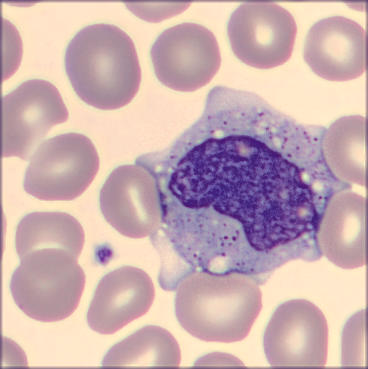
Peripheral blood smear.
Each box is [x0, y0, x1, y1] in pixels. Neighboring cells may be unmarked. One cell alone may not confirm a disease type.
Monocyte: [149, 87, 330, 291]